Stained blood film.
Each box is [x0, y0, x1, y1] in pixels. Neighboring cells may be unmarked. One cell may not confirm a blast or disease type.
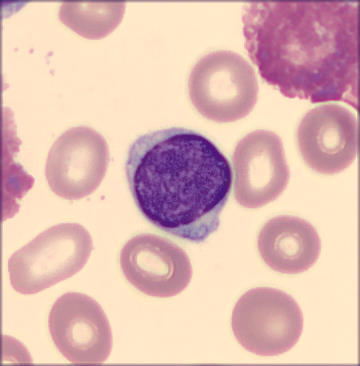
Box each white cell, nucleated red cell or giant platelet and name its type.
Chronic lymphocytic leukemia cell: [1, 2, 46, 21]
Chronic lymphocytic leukemia cell: [124, 124, 232, 243]